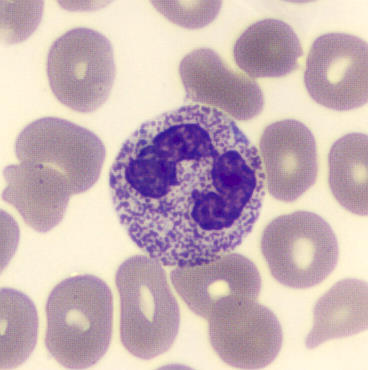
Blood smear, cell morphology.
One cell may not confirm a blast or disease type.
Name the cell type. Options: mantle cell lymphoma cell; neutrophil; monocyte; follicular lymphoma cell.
Neutrophil.